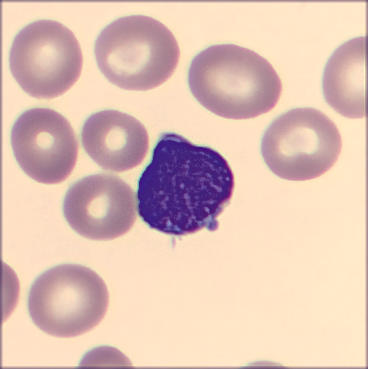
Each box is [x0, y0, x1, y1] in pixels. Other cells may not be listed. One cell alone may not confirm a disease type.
Blood smear, cell morphology.
[135, 130, 233, 237]: lymphoblast